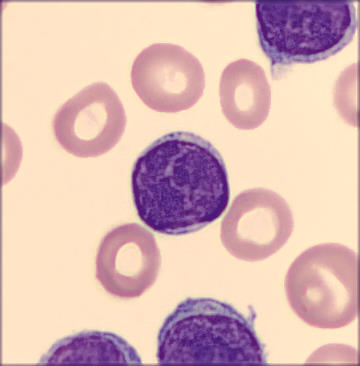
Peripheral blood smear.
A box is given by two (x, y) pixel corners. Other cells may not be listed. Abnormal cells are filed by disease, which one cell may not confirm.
3 cells are marked: chronic lymphocytic leukemia cell (3).
Chronic lymphocytic leukemia cell: (130, 128)-(229, 236)
Chronic lymphocytic leukemia cell: (134, 285)-(274, 366)
Chronic lymphocytic leukemia cell: (252, 0)-(357, 74)